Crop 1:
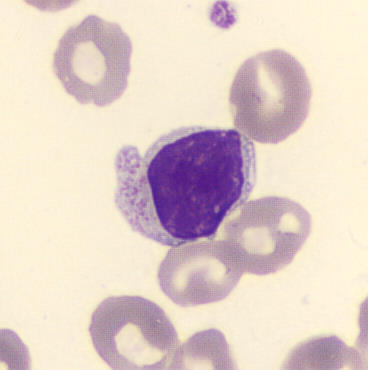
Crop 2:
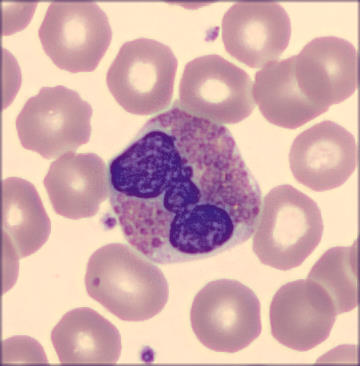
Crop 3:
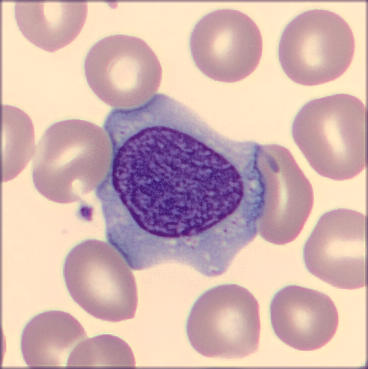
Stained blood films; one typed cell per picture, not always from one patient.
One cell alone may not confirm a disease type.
Crop 1: large granular lymphocyte
Crop 2: eosinophil
Crop 3: hyperbasophilic/activated lymphocyte